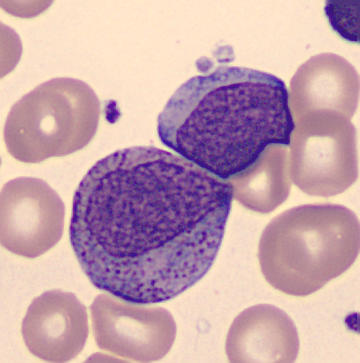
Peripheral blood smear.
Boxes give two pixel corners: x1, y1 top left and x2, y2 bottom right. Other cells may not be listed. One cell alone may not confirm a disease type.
x1=68 y1=143 x2=232 y2=305: promyelocyte